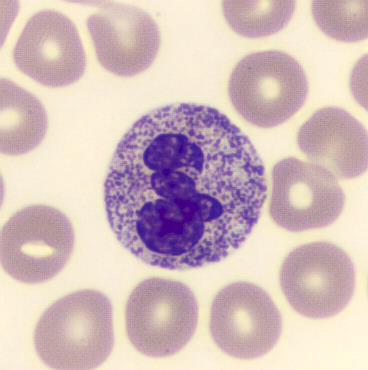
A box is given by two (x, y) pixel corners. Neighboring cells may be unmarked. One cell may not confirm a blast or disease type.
Microscope photo of a blood film.
(99, 100)-(270, 273): neutrophil